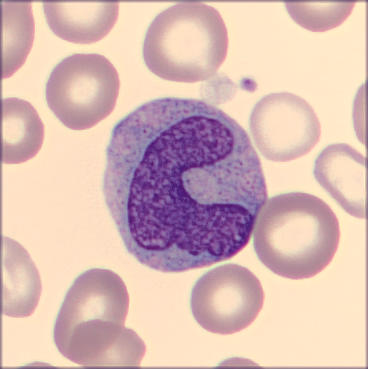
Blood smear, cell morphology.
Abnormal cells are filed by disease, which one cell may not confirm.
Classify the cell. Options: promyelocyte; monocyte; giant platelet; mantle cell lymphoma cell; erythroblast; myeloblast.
This is a monocyte.